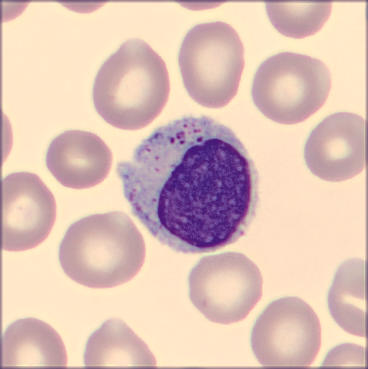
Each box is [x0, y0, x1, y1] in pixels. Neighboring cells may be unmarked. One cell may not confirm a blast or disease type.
Stained blood film.
Large granular lymphocyte: [118, 115, 259, 257]